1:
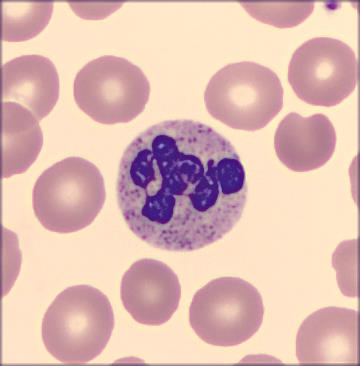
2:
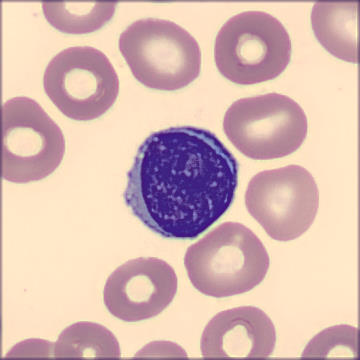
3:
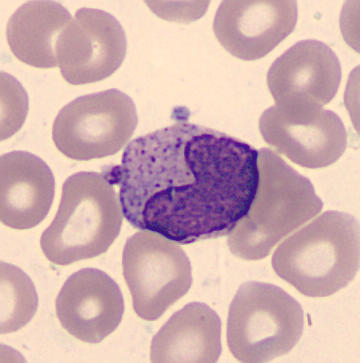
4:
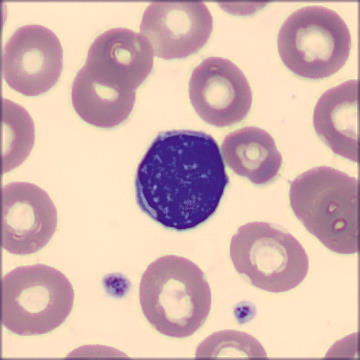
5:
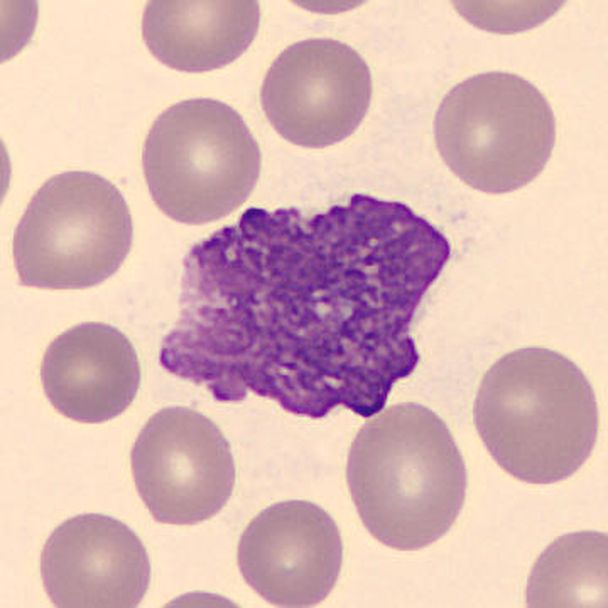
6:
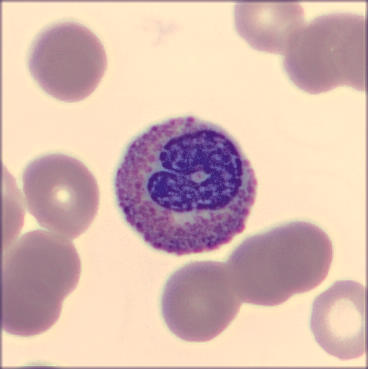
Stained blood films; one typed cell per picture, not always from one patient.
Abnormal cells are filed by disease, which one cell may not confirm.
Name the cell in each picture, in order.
1: neutrophil
2: mantle cell lymphoma cell
3: metamyelocyte
4: lymphocyte
5: lysed cell
6: eosinophil